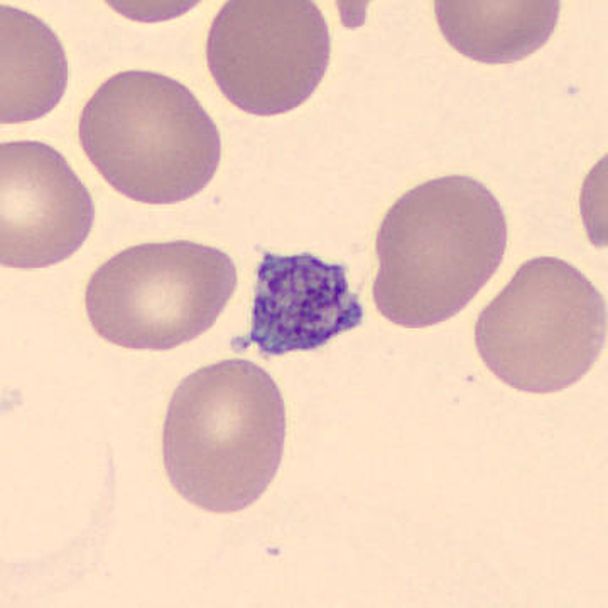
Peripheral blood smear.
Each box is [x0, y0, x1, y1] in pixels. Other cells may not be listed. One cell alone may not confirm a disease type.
Giant platelet: [244, 251, 363, 358]